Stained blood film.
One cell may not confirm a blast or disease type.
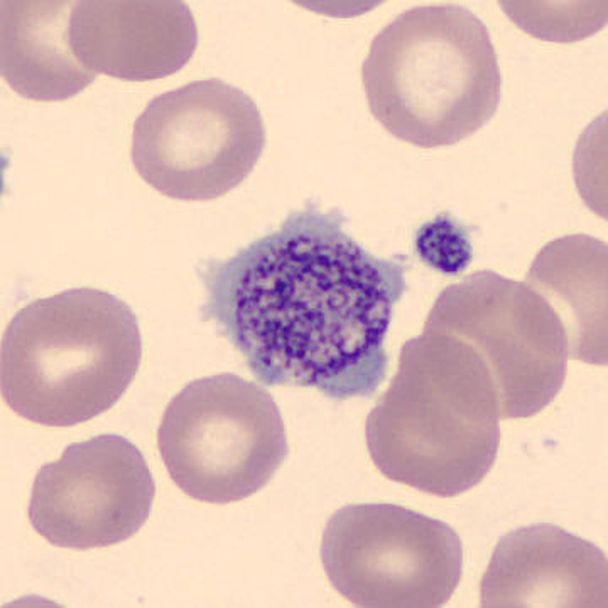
Giant platelet.